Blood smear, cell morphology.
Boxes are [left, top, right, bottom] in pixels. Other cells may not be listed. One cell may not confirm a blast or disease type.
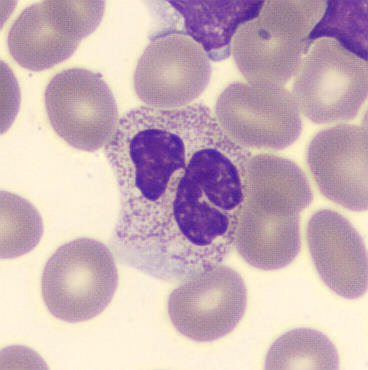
Neutrophil: [102, 100, 251, 281]